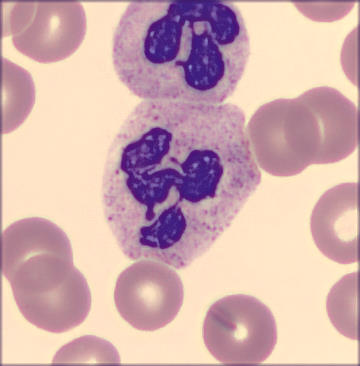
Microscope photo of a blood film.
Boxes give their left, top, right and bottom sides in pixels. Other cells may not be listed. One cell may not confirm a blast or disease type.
Neutrophil: left=98, top=98, right=260, bottom=270